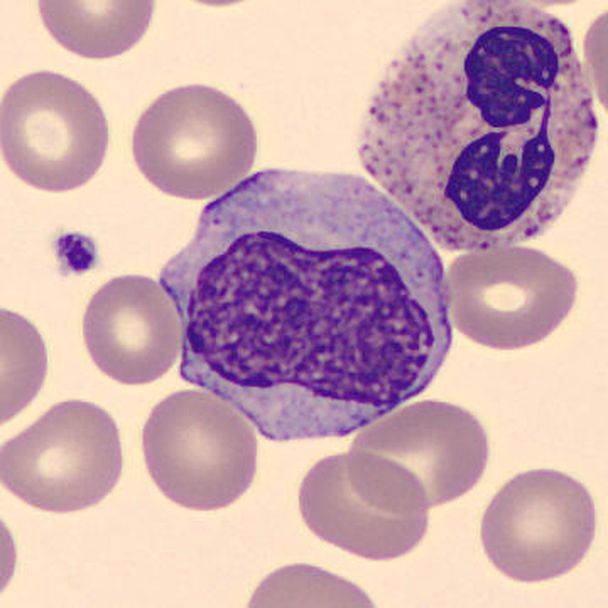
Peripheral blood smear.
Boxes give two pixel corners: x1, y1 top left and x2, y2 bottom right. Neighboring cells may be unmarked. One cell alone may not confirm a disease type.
Monocyte: x1=160 y1=169 x2=455 y2=444
Neutrophil: x1=355 y1=2 x2=600 y2=253